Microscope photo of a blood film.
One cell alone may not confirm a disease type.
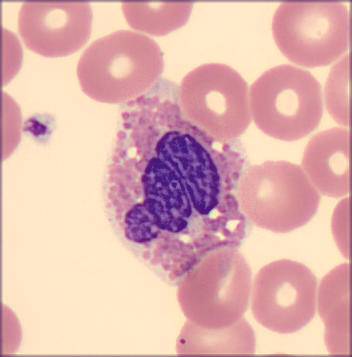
Eosinophil.